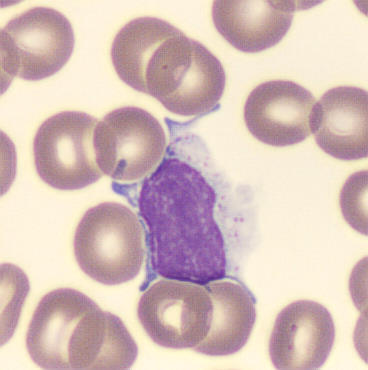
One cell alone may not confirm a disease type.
Microscope photo of a blood film.
Large granular lymphocyte.